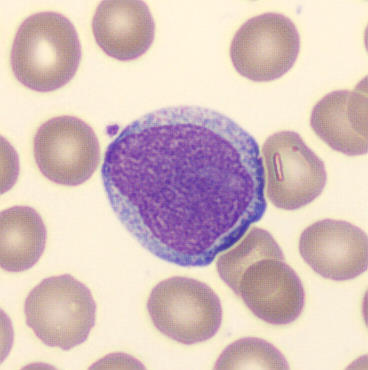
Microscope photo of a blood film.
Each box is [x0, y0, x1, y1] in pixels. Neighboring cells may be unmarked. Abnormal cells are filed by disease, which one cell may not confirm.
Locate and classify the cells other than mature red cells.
Monoblast: [97, 101, 268, 270]